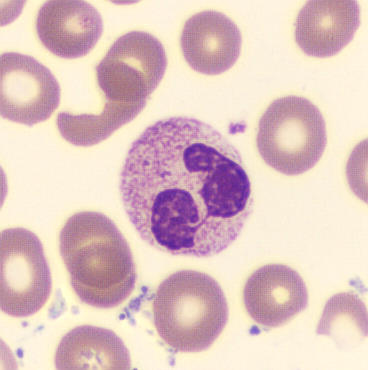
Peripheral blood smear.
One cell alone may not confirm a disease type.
This is a neutrophil.